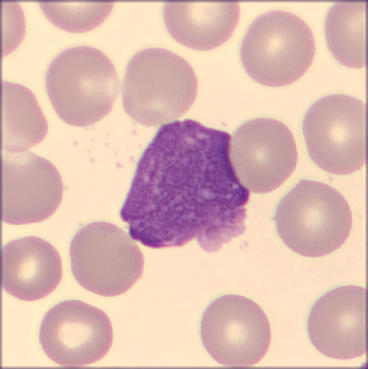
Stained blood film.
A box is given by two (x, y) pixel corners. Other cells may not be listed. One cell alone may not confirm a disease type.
(119, 118)-(251, 252): lysed cell